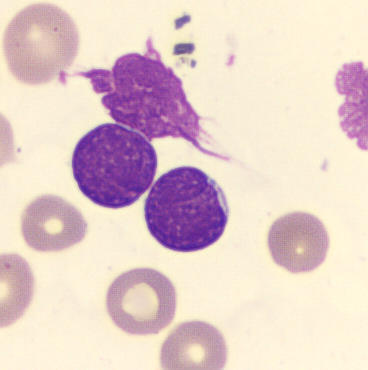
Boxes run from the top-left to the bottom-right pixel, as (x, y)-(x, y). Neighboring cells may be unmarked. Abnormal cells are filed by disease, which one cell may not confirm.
Microscope photo of a blood film.
3 cells are marked: follicular lymphoma cell (2) and lysed cell (1).
(69, 120)-(157, 208): follicular lymphoma cell
(71, 36)-(224, 128): lysed cell
(144, 163)-(231, 253): follicular lymphoma cell